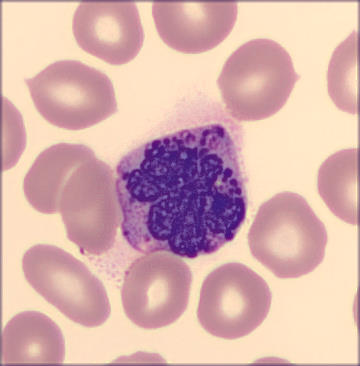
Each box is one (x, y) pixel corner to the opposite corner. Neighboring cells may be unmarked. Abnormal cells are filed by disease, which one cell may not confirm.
Peripheral blood smear.
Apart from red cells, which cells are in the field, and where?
Basophil: (113, 97) to (251, 260)